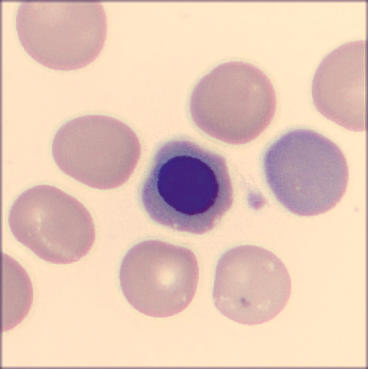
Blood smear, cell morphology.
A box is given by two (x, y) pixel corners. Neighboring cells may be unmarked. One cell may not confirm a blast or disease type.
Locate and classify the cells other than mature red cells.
Erythroblast: (141, 137)-(232, 235)